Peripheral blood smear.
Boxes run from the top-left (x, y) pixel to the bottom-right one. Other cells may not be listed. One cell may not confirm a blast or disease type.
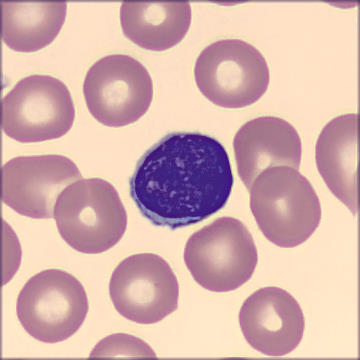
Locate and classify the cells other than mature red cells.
Chronic lymphocytic leukemia cell: (129, 129) to (234, 230)